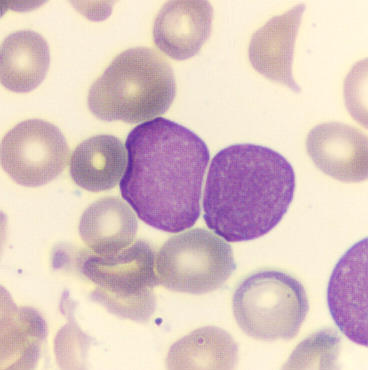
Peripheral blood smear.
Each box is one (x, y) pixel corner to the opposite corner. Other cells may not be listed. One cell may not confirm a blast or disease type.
Lymphoblast: (119, 117) to (210, 232)
Lymphoblast: (201, 139) to (297, 243)